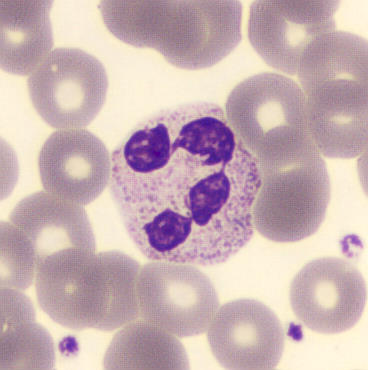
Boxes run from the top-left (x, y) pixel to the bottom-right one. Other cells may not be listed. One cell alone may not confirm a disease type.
Microscope photo of a blood film.
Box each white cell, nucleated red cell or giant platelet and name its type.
Neutrophil: (109, 99) to (260, 266)